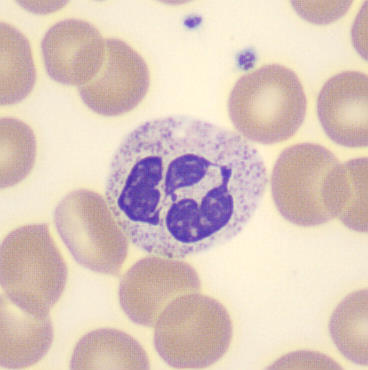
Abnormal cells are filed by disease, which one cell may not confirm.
Stained blood film.
Classified as a neutrophil.